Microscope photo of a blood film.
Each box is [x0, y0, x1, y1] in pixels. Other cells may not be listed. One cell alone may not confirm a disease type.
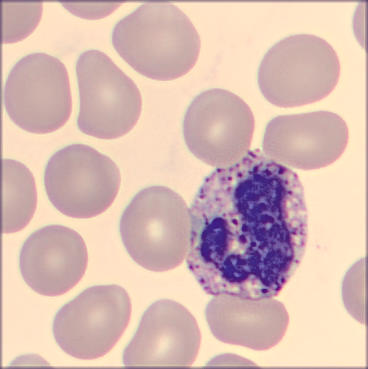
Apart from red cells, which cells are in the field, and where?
Basophil: [184, 149, 310, 300]